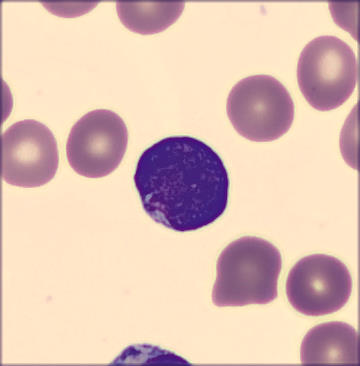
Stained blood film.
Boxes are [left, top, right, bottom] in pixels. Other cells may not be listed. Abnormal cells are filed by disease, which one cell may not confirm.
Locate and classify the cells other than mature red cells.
Follicular lymphoma cell: [92, 341, 208, 365]
Follicular lymphoma cell: [132, 133, 230, 232]